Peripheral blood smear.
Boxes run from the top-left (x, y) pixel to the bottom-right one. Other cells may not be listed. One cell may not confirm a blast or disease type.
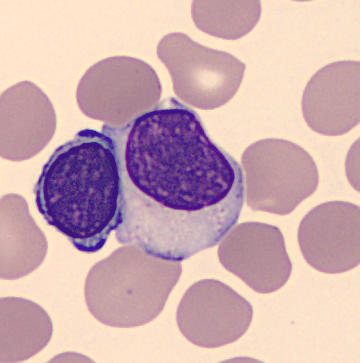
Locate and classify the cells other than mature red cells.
Large granular lymphocyte: (33, 126) to (124, 252)
Large granular lymphocyte: (119, 96) to (243, 262)